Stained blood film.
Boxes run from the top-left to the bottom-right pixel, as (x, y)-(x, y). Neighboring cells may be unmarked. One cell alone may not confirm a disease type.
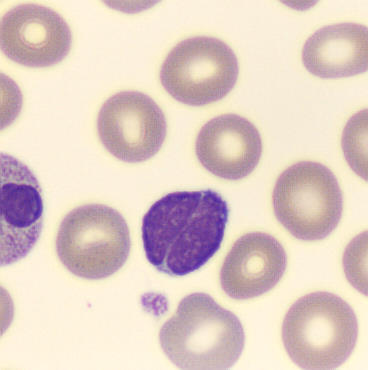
(139, 187)-(231, 277): follicular lymphoma cell